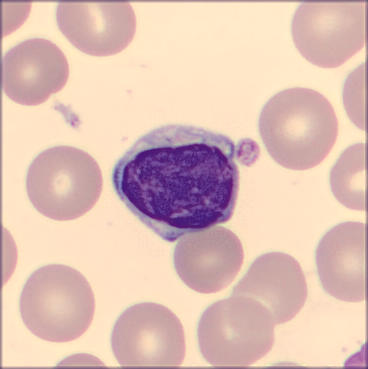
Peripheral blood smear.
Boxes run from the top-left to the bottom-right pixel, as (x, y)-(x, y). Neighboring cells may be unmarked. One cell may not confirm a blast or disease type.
Chronic lymphocytic leukemia cell: (111, 120)-(240, 241)
Chronic lymphocytic leukemia cell: (339, 333)-(365, 368)